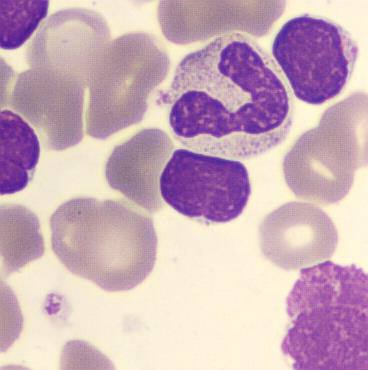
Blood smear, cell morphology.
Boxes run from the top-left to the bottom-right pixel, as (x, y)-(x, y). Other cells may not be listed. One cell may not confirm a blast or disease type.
3 cells are marked: neutrophil (1), follicular lymphoma cell (1) and lysed cell (1).
(128, 7)-(300, 147): neutrophil
(148, 145)-(241, 224): follicular lymphoma cell
(282, 250)-(368, 370): lysed cell